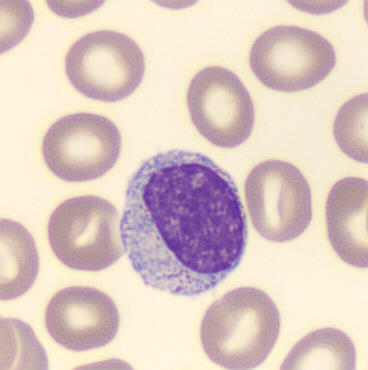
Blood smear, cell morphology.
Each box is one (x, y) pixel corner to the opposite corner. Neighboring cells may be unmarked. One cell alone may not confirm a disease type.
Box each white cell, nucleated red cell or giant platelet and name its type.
Large granular lymphocyte: (115, 141) to (251, 300)